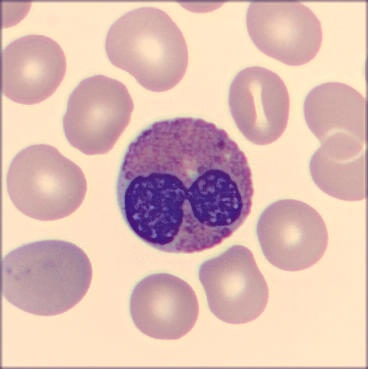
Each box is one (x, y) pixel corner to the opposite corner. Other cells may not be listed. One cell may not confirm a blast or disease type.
Blood smear, cell morphology.
Eosinophil: (113, 115) to (255, 258)